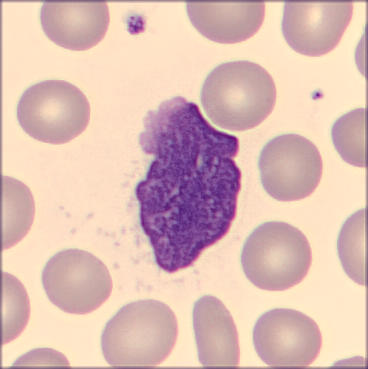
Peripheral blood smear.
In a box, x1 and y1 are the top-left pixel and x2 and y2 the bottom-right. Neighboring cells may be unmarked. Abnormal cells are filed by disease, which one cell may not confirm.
x1=131 y1=99 x2=243 y2=274: lysed cell